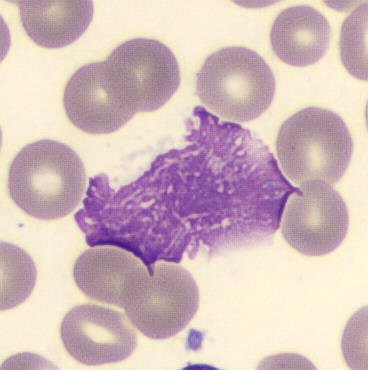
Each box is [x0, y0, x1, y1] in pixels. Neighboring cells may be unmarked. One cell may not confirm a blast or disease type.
Stained blood film.
Lysed cell: [79, 106, 290, 266]